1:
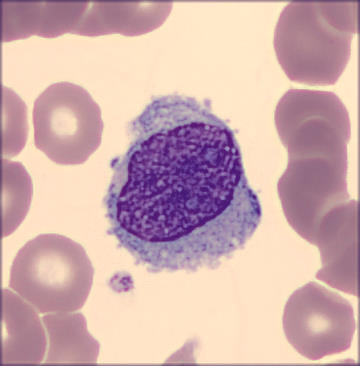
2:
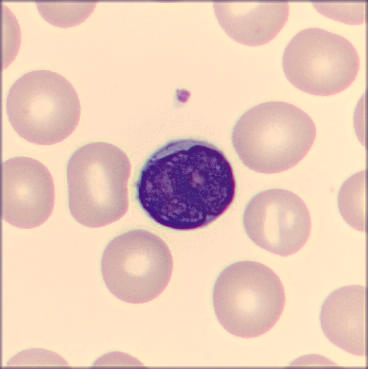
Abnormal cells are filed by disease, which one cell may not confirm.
Separate pictures from peripheral blood smears.
1: monocyte
2: Sézary cell